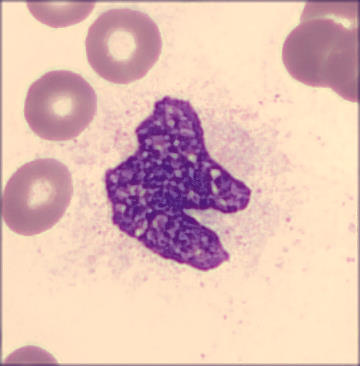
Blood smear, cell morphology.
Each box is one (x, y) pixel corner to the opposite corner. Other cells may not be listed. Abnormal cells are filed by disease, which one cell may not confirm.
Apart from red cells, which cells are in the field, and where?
Lysed cell: (100, 98) to (254, 275)